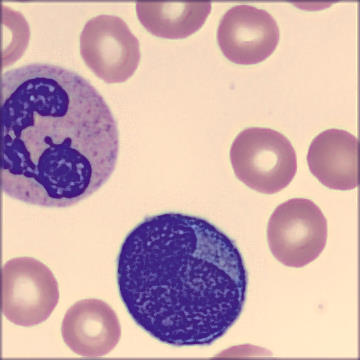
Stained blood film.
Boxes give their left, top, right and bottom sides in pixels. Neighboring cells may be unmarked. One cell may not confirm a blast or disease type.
left=113, top=208, right=250, bottom=348: acute promyelocytic leukemia (AML-M3) cell